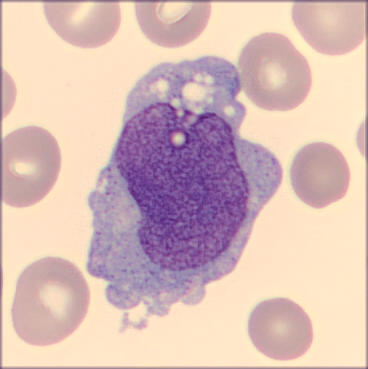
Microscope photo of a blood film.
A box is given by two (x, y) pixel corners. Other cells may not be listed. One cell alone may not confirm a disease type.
(84, 51)-(277, 323): monoblast